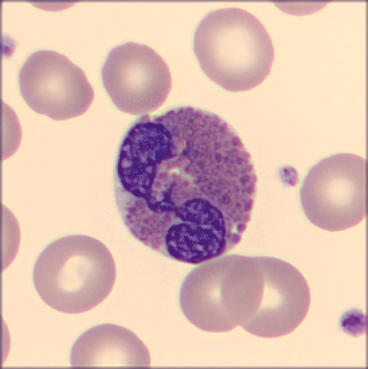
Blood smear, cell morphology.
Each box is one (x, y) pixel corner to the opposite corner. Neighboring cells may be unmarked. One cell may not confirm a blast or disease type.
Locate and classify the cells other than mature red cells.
Eosinophil: (111, 106) to (257, 265)